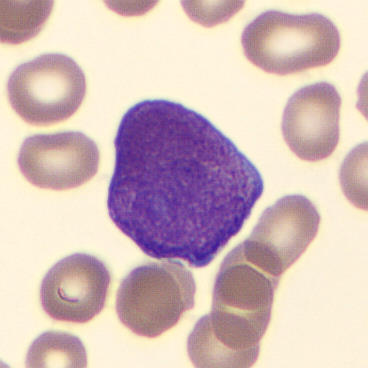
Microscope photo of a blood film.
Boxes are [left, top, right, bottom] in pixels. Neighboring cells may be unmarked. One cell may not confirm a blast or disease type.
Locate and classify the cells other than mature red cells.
Acute promyelocytic leukemia (AML-M3) cell: [104, 94, 266, 268]